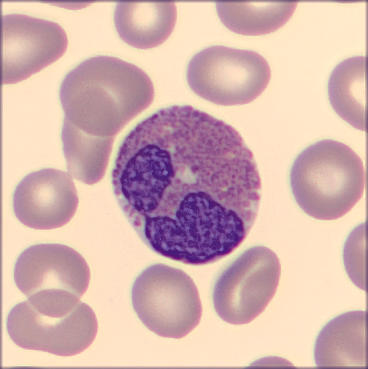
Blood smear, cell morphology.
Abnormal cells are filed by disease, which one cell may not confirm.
This is an eosinophil.